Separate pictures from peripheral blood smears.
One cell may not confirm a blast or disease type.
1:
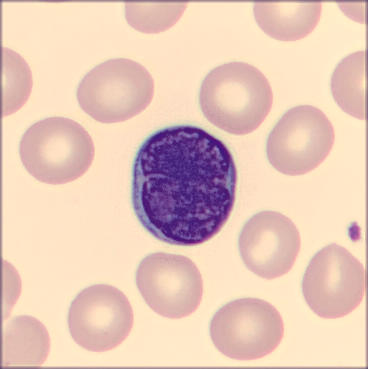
Lymphoblast.
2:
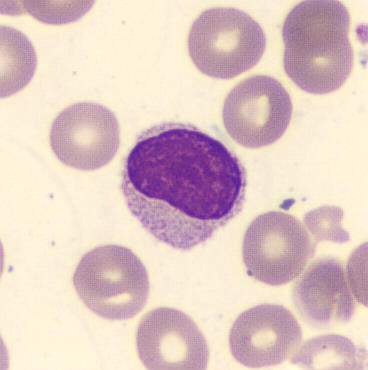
Lymphocyte.
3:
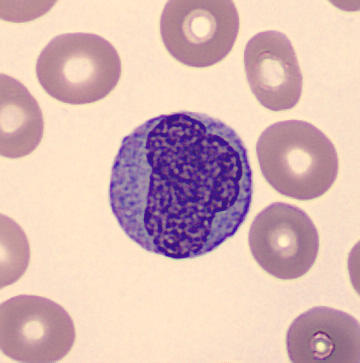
Monoblast.
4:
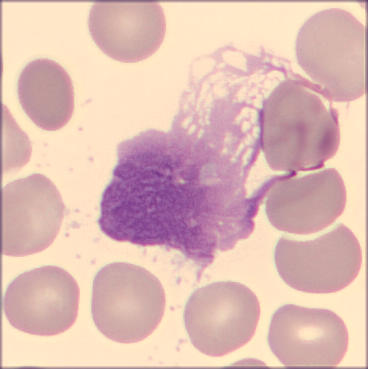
Lysed cell.
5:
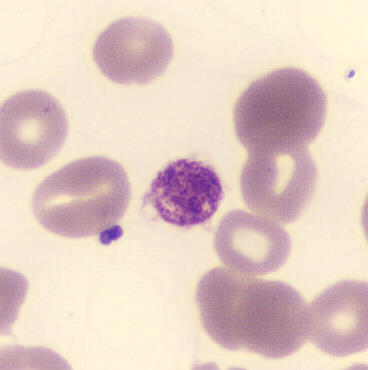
Giant platelet.
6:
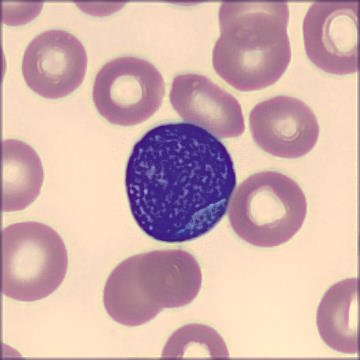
Undifferentiated blast.